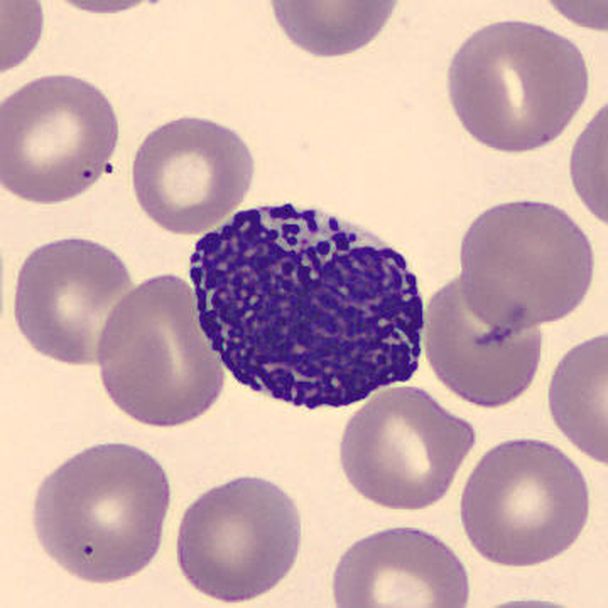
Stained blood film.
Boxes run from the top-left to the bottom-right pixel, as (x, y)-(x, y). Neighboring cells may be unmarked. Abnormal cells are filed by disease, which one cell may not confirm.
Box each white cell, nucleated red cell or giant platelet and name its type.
Basophil: (188, 199)-(427, 414)